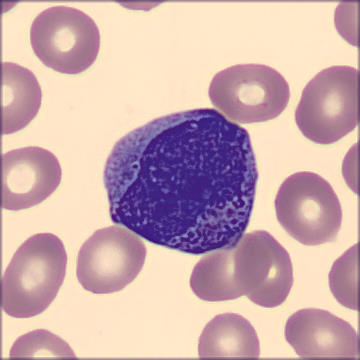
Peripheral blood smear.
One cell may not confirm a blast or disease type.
Cell type: acute promyelocytic leukemia (AML-M3) cell.